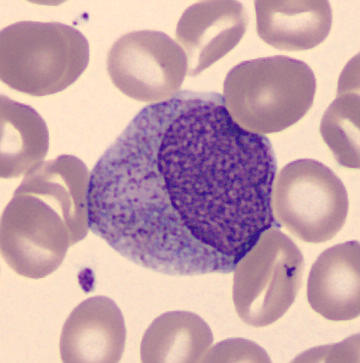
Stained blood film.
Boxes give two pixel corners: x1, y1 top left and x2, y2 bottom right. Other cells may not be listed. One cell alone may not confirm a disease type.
Promyelocyte: x1=84 y1=86 x2=278 y2=278